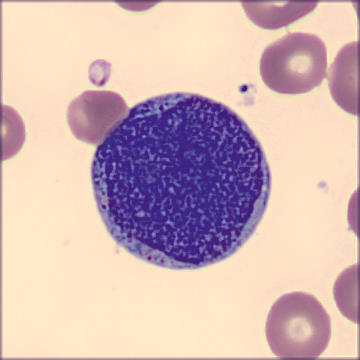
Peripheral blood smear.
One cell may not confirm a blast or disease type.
Cell type: acute promyelocytic leukemia (AML-M3) cell.